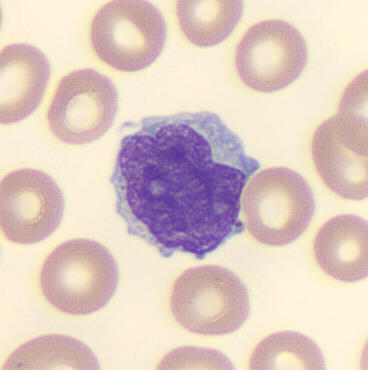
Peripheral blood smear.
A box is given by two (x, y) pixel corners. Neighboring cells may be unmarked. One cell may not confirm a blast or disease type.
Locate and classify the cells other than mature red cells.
Lymphoblast: (108, 103)-(259, 261)